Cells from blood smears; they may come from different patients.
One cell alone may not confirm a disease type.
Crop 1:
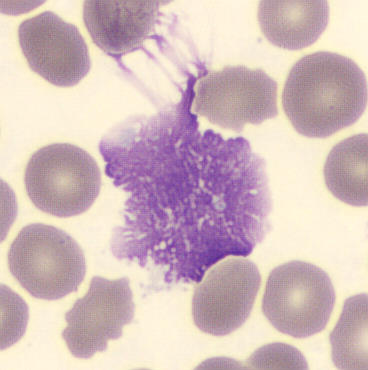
Lysed cell.
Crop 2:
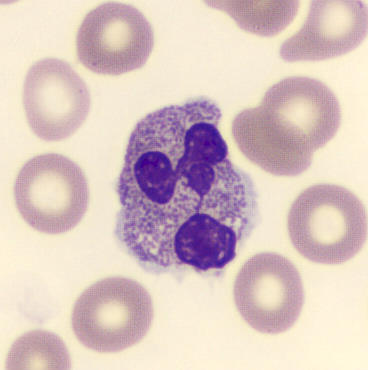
Neutrophil.
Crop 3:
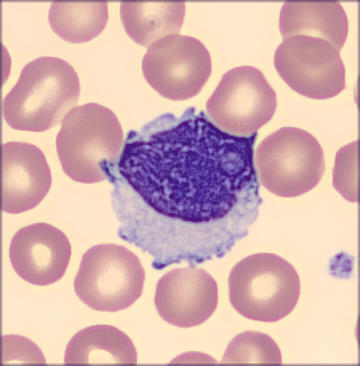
Marginal zone lymphoma cell.